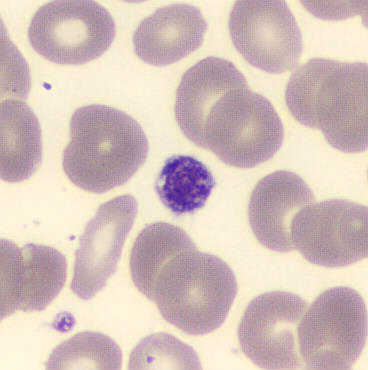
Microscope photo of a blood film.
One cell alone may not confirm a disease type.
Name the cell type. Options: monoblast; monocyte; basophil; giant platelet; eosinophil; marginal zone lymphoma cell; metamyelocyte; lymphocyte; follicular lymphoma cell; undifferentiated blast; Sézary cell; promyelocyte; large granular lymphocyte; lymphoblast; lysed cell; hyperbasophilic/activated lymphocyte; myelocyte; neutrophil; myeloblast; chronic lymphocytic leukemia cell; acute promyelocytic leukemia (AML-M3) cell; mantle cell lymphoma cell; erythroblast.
This is a giant platelet.